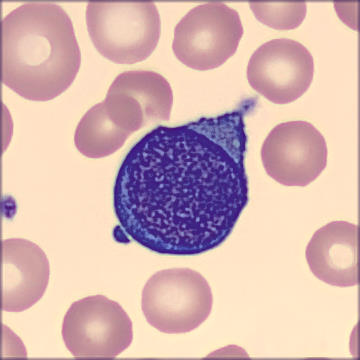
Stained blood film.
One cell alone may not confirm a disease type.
The cell is a lymphoblast.